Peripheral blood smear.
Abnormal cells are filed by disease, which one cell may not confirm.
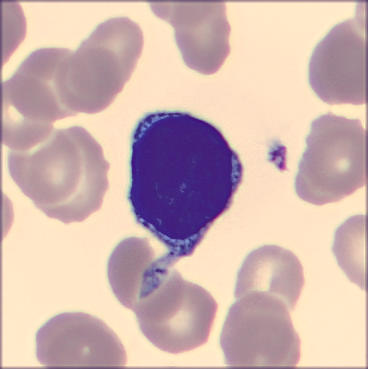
The cell is a Sézary cell.